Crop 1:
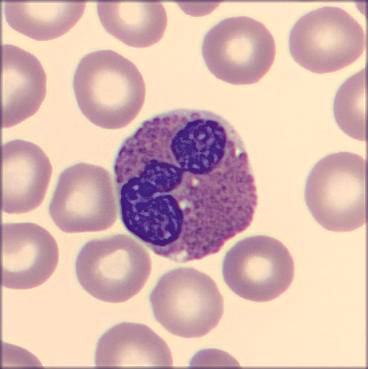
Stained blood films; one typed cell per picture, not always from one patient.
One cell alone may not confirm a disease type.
Eosinophil.
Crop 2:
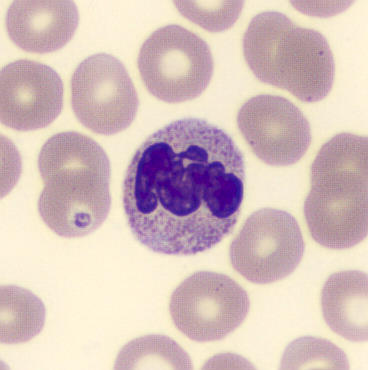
Neutrophil.